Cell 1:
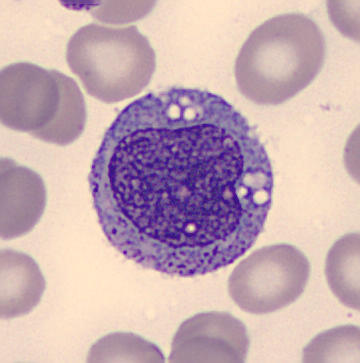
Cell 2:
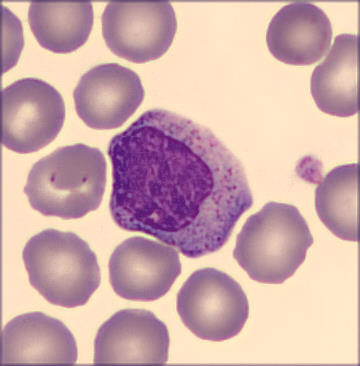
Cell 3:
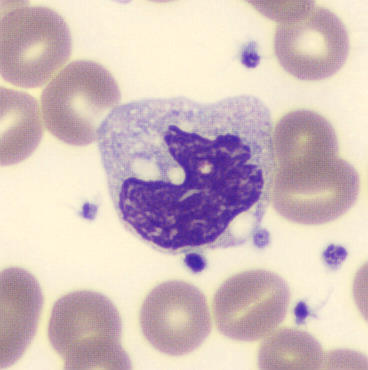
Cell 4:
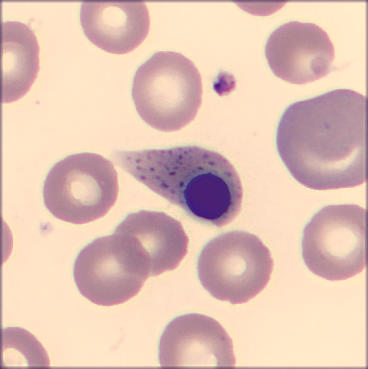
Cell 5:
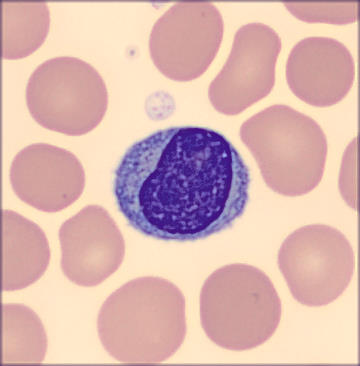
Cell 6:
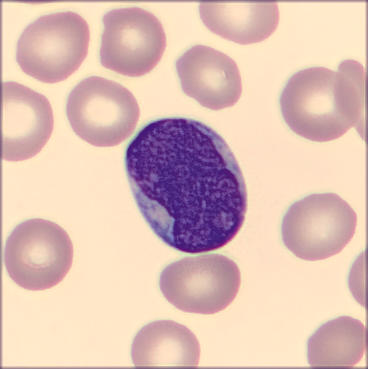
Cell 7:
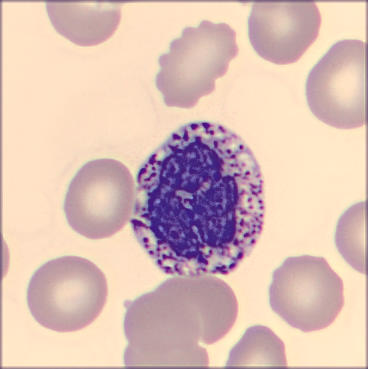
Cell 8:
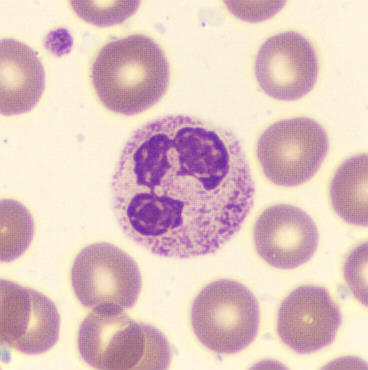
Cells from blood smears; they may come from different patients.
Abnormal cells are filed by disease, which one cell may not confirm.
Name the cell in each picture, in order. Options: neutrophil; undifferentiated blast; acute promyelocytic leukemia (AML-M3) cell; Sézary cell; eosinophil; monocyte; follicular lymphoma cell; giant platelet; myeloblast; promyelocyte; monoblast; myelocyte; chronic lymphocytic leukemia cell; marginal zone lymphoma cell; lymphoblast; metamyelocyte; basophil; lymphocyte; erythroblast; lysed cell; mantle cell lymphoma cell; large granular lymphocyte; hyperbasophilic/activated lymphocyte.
Cell 1: monoblast
Cell 2: myelocyte
Cell 3: monocyte
Cell 4: erythroblast
Cell 5: lymphocyte
Cell 6: lymphoblast
Cell 7: basophil
Cell 8: neutrophil